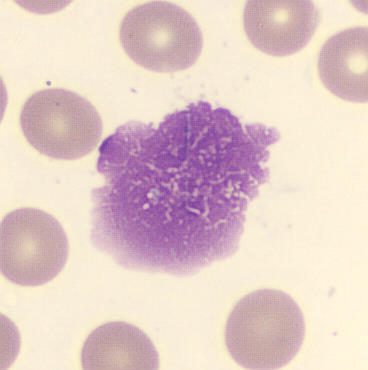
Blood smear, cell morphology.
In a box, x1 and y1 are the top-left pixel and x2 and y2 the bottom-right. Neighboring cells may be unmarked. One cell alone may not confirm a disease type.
Lysed cell: x1=87 y1=97 x2=275 y2=277